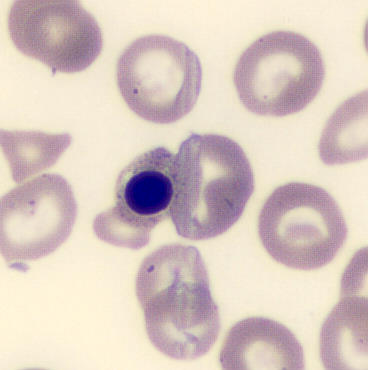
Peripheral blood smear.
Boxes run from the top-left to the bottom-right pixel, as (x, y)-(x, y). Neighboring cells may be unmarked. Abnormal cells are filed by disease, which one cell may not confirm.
Erythroblast: (93, 140)-(184, 246)